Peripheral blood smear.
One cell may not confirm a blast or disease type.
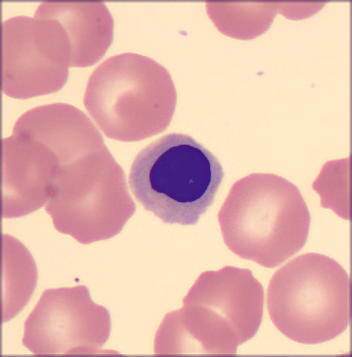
Erythroblast.